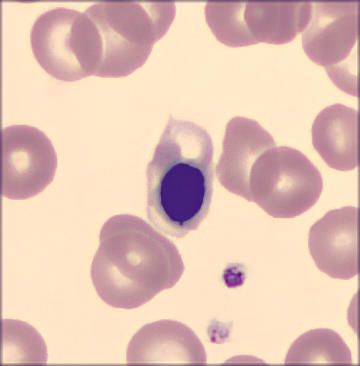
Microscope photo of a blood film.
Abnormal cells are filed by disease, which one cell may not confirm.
This is an erythroblast.